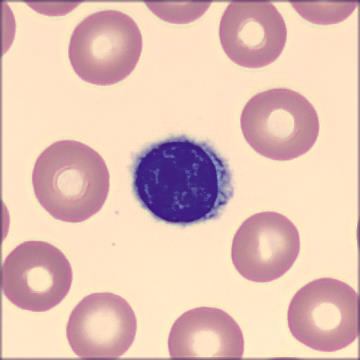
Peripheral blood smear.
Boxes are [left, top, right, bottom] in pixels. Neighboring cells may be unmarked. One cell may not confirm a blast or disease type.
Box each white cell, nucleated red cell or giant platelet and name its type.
Chronic lymphocytic leukemia cell: [130, 132, 235, 226]